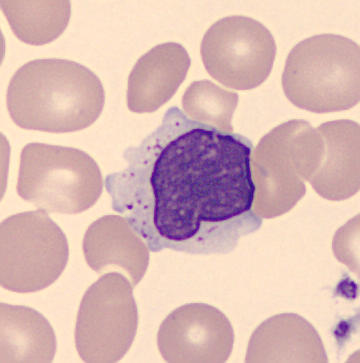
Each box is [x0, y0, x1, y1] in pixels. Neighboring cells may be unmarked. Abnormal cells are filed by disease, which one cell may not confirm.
Peripheral blood smear.
[113, 107, 261, 257]: large granular lymphocyte